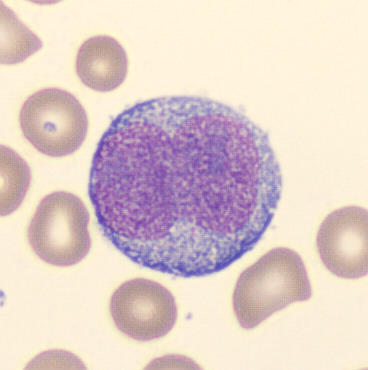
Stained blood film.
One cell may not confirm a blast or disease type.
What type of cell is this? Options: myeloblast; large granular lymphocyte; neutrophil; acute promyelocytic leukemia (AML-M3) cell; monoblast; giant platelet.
This is a monoblast.